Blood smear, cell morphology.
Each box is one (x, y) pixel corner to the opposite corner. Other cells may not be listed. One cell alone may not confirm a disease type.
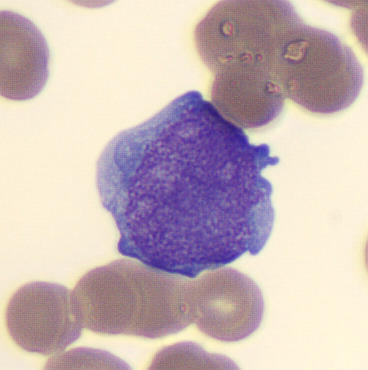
(95, 87) to (281, 279): undifferentiated blast